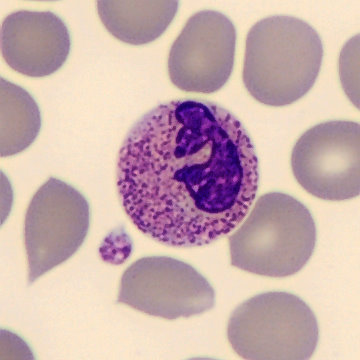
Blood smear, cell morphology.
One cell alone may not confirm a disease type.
Classified as a neutrophil.